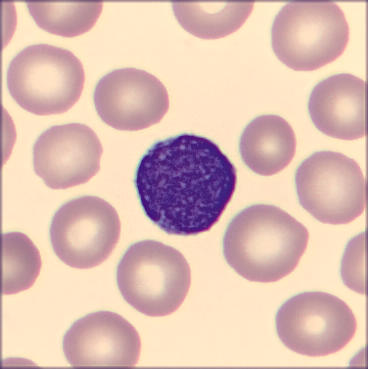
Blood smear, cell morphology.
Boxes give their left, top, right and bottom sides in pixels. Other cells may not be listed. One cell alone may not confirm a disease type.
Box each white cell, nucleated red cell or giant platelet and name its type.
Follicular lymphoma cell: left=132, top=130, right=236, bottom=237